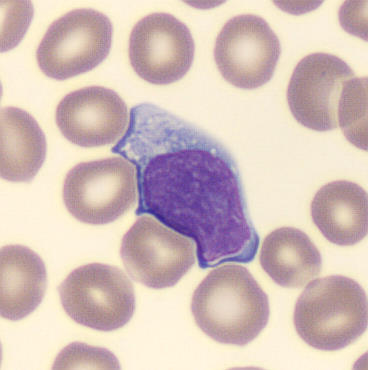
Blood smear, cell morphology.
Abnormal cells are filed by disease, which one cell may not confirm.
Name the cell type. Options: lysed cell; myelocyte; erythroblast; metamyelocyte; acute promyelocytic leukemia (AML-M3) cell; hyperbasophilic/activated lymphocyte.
The cell is a hyperbasophilic/activated lymphocyte.